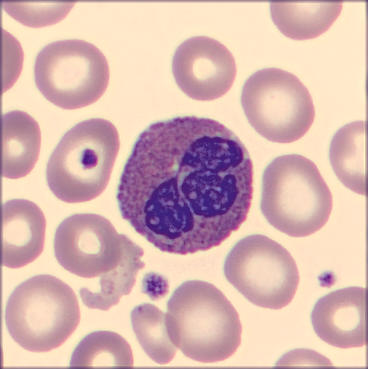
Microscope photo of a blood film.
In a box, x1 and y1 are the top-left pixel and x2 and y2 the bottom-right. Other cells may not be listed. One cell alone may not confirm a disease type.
x1=115 y1=114 x2=257 y2=258: eosinophil